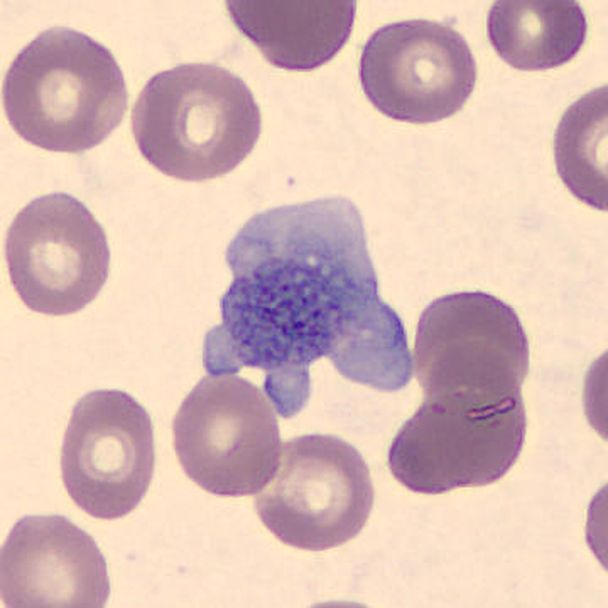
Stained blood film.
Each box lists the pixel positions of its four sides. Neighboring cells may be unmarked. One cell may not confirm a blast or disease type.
Giant platelet: left=203, top=197, right=410, bottom=415